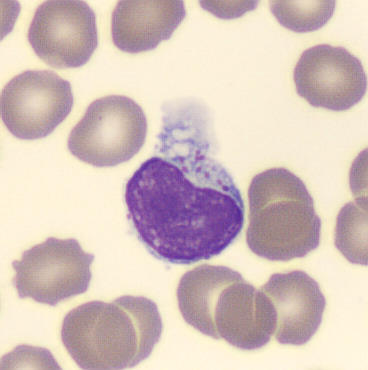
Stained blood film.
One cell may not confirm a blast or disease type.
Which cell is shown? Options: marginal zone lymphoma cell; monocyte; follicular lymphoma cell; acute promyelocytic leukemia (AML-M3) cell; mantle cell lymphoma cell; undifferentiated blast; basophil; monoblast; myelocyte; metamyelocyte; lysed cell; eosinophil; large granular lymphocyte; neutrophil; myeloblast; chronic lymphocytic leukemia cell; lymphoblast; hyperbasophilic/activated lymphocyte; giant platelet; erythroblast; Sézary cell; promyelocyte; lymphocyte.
The cell is a large granular lymphocyte.